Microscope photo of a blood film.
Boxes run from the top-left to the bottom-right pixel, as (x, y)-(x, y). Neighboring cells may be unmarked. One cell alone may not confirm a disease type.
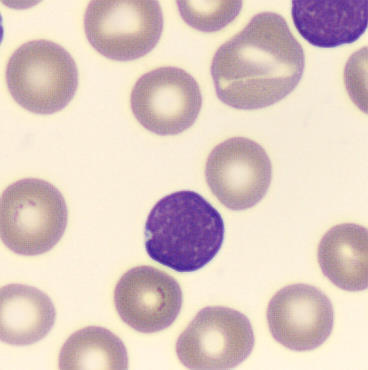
Follicular lymphoma cell: (142, 189)-(225, 274)